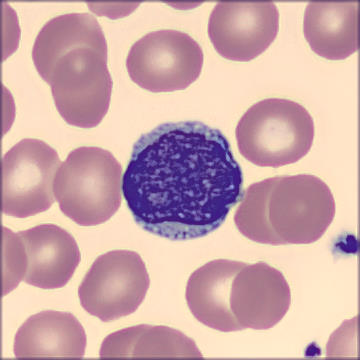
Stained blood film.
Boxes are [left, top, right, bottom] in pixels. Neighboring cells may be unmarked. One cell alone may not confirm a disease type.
Chronic lymphocytic leukemia cell: [121, 118, 244, 242]